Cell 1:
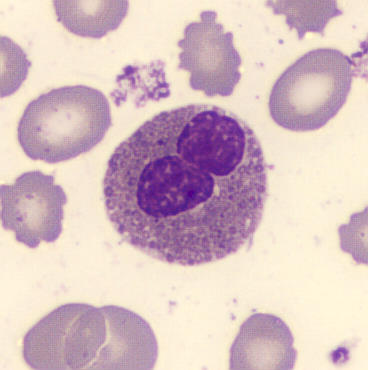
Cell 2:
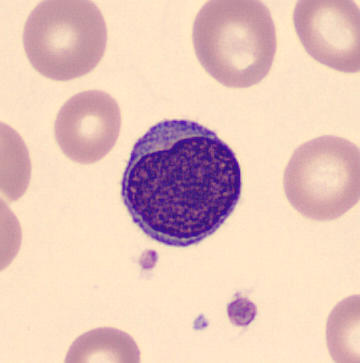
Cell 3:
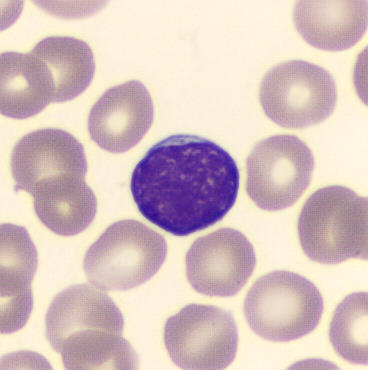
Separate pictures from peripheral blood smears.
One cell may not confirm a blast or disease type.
Cell 1: eosinophil
Cell 2: marginal zone lymphoma cell
Cell 3: marginal zone lymphoma cell